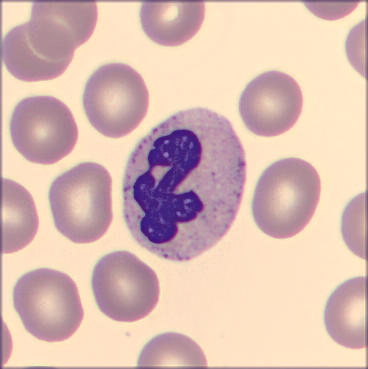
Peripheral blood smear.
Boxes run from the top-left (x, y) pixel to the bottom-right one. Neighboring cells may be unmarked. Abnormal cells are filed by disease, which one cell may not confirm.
Neutrophil: (120, 103) to (247, 264)